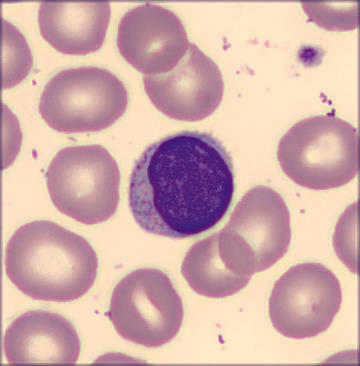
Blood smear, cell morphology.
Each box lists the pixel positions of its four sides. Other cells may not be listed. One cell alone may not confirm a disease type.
Large granular lymphocyte: left=126, top=129, right=236, bottom=239